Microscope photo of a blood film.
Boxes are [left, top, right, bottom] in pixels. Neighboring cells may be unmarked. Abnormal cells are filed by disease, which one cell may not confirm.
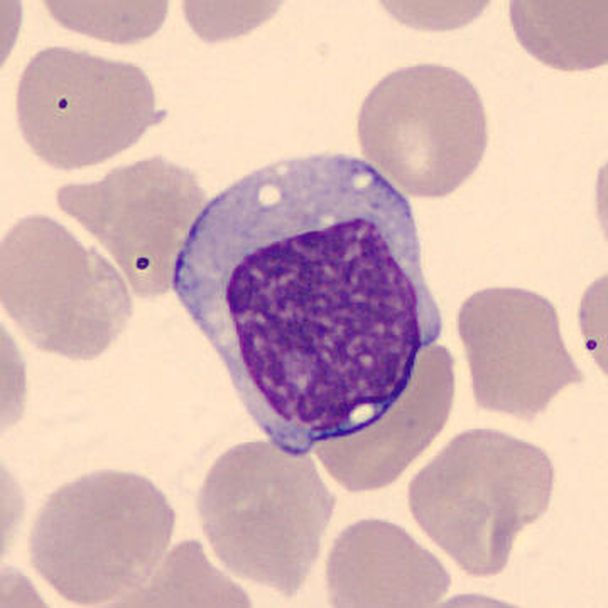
Marginal zone lymphoma cell: [172, 144, 449, 489]